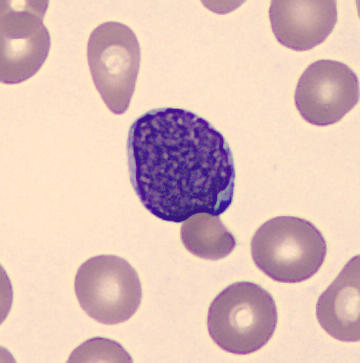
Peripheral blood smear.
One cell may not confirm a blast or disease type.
The cell is a lymphoblast.